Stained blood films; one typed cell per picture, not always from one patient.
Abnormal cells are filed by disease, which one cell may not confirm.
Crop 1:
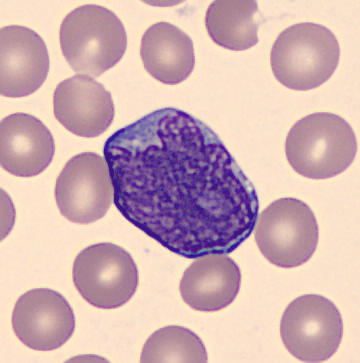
Lymphoblast.
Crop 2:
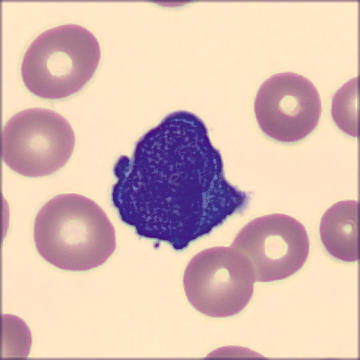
Acute promyelocytic leukemia (AML-M3) cell.
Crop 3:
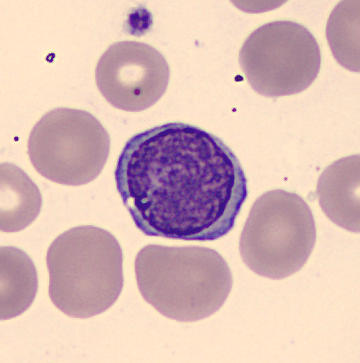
Chronic lymphocytic leukemia cell.
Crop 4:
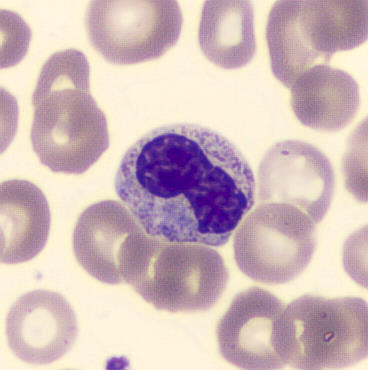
Metamyelocyte.